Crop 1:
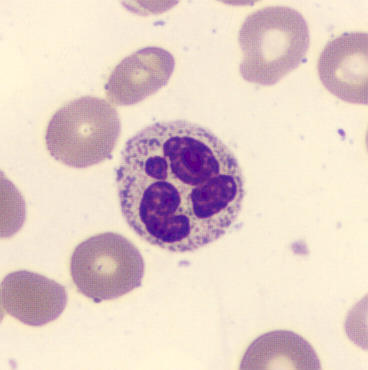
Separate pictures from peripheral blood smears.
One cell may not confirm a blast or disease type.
Neutrophil.
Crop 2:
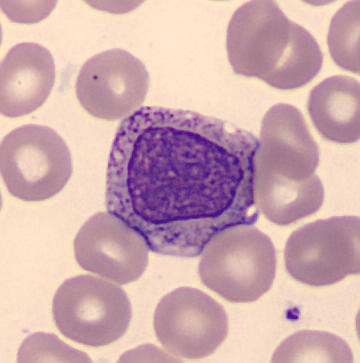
Myelocyte.